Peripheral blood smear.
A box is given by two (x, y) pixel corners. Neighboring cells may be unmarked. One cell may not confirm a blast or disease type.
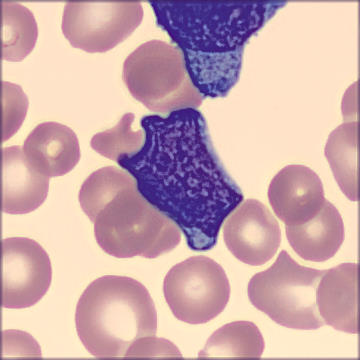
Lymphoblast: (120, 101)-(244, 249)
Lymphoblast: (144, 0)-(279, 73)